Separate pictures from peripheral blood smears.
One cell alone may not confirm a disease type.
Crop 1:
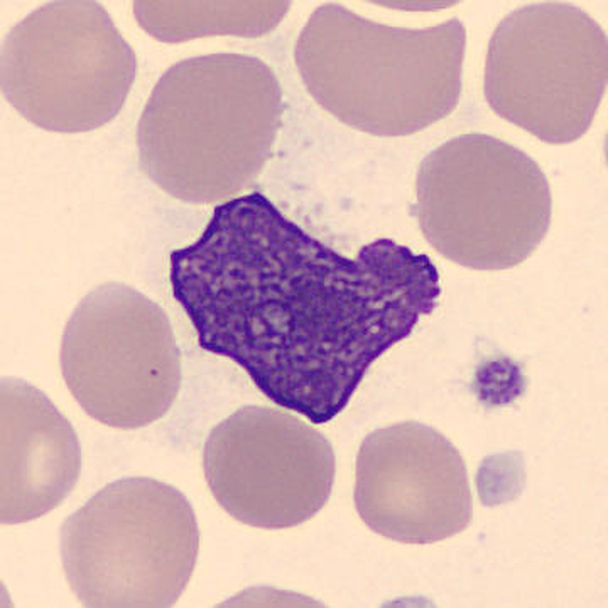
Lysed cell.
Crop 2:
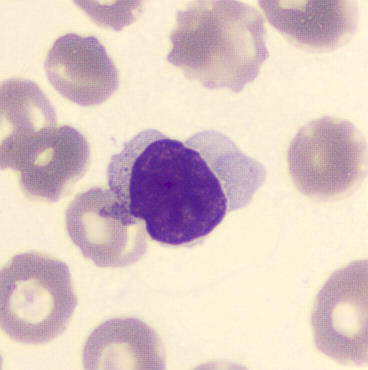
Lymphocyte.